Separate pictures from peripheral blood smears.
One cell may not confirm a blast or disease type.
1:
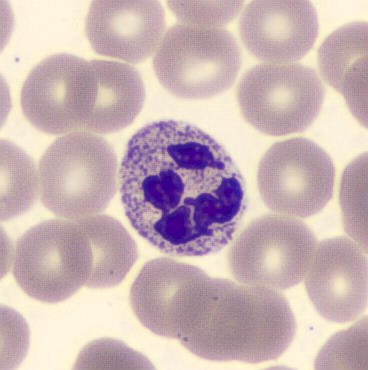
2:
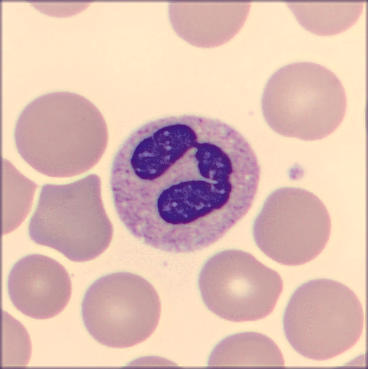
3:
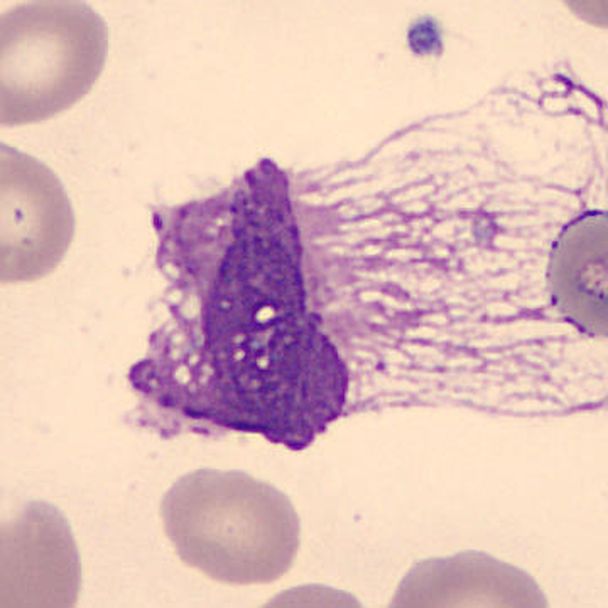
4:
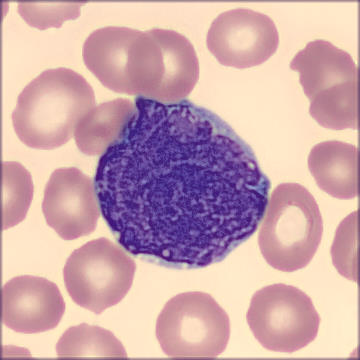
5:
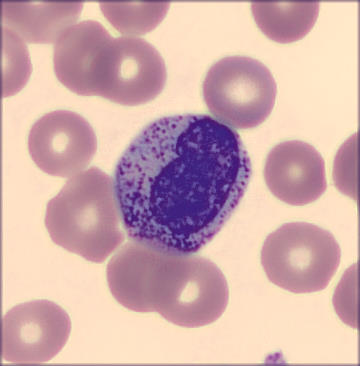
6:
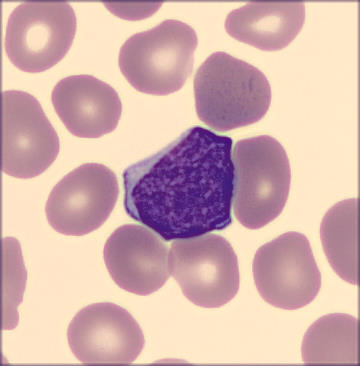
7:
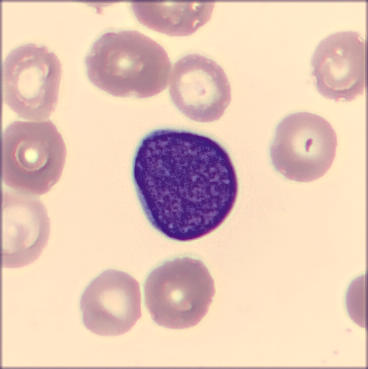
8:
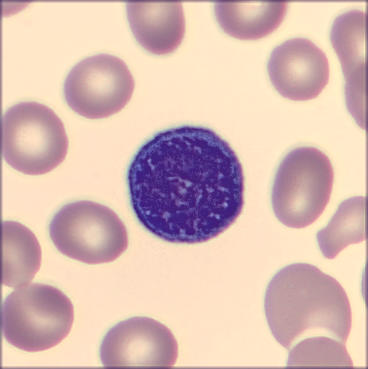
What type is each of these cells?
1: neutrophil
2: neutrophil
3: lysed cell
4: undifferentiated blast
5: metamyelocyte
6: follicular lymphoma cell
7: lymphoblast
8: erythroblast